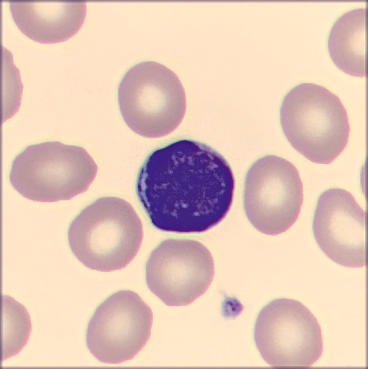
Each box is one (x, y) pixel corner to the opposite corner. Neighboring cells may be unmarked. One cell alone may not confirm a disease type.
Blood smear, cell morphology.
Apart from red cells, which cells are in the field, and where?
Chronic lymphocytic leukemia cell: (134, 136) to (235, 234)